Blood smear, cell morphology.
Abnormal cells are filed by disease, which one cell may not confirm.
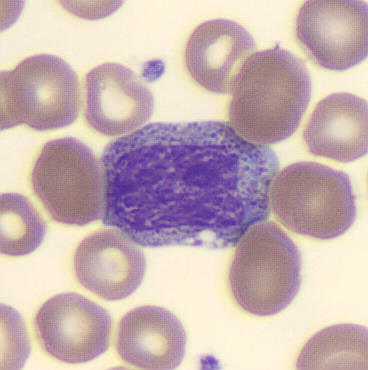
Myelocyte.